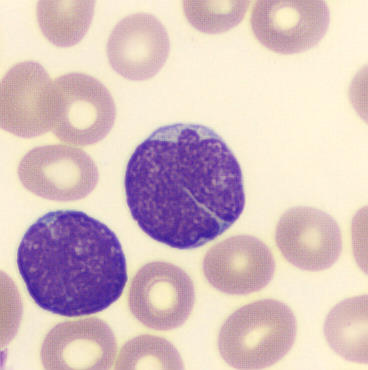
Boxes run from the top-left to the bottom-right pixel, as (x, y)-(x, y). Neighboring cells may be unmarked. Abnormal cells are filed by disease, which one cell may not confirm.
Peripheral blood smear.
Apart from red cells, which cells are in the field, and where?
Mantle cell lymphoma cell: (16, 207)-(129, 318)
Mantle cell lymphoma cell: (121, 120)-(249, 250)